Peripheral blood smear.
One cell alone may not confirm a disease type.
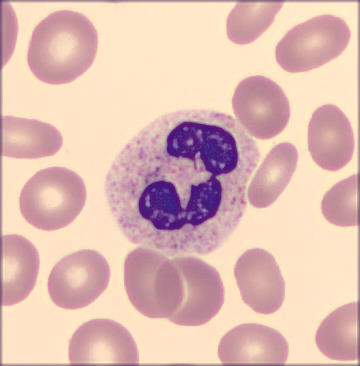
The cell is a neutrophil.